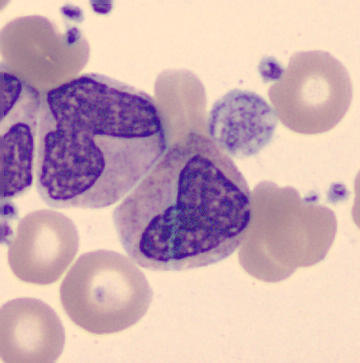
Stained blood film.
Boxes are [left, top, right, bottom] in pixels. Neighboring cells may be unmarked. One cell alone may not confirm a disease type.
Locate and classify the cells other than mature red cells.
Metamyelocyte: [34, 70, 167, 210]
Metamyelocyte: [113, 133, 254, 274]